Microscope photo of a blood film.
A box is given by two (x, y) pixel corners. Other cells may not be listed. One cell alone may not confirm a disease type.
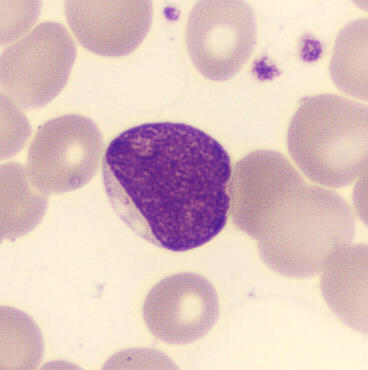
Myeloblast: (101, 118)-(235, 254)